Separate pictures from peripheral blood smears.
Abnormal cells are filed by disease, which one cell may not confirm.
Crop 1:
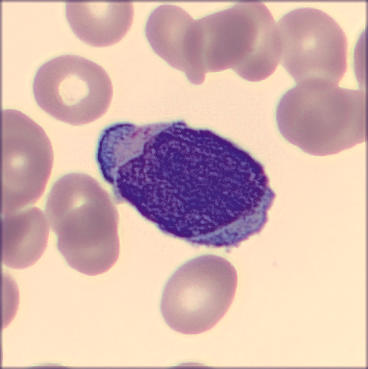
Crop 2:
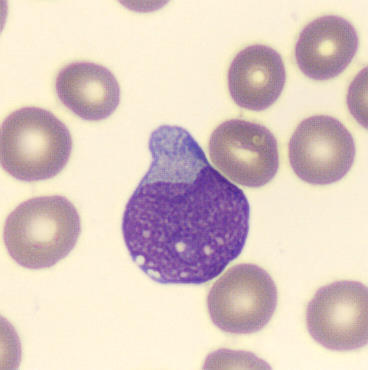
Crop 1: acute promyelocytic leukemia (AML-M3) cell
Crop 2: undifferentiated blast